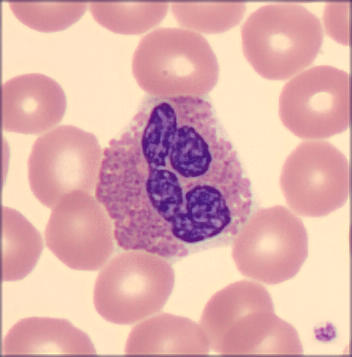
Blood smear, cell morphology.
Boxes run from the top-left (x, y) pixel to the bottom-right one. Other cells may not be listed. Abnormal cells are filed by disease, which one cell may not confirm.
Eosinophil: (95, 91) to (253, 260)